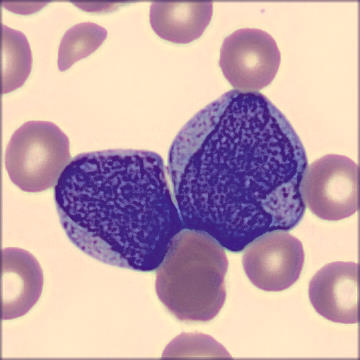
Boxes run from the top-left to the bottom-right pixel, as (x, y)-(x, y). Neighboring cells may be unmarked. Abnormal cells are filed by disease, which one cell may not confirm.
Microscope photo of a blood film.
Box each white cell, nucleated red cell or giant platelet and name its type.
Acute promyelocytic leukemia (AML-M3) cell: (52, 146)-(181, 272)
Acute promyelocytic leukemia (AML-M3) cell: (166, 88)-(309, 251)